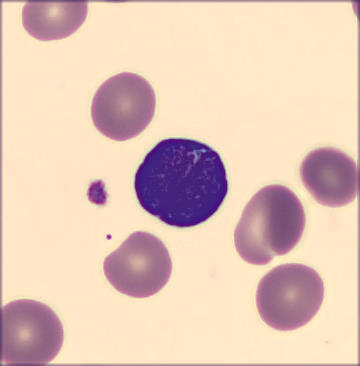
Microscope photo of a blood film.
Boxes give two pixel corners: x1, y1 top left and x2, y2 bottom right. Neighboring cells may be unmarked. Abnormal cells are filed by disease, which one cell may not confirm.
x1=132 y1=135 x2=228 y2=228: follicular lymphoma cell